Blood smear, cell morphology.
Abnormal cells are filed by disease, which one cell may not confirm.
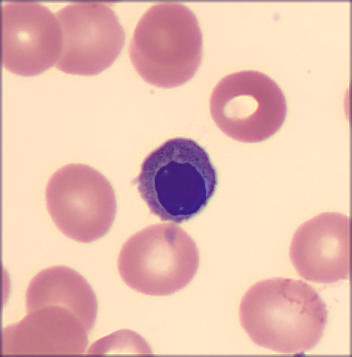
Cell type: erythroblast.